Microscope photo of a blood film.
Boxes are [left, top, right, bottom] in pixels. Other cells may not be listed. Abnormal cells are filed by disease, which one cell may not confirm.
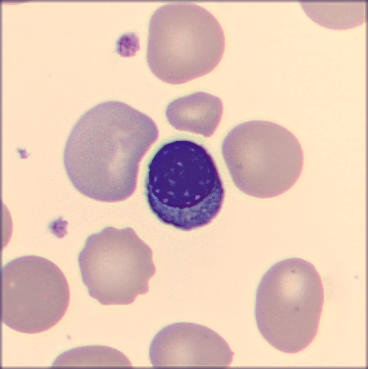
Erythroblast: [142, 137, 225, 231]